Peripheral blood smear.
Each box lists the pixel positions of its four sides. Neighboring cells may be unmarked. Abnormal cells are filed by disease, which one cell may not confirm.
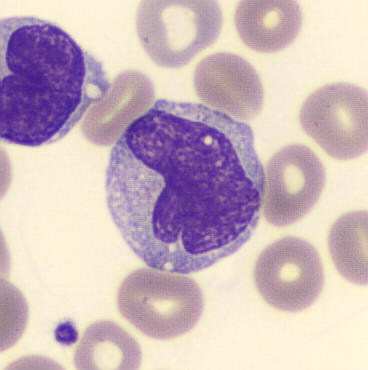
left=101, top=98, right=270, bottom=277: monocyte